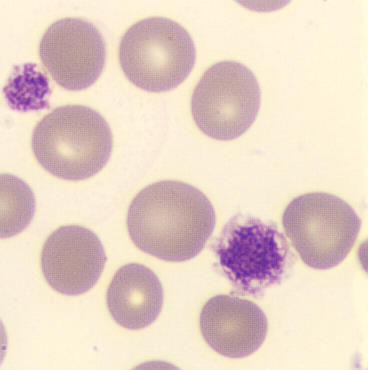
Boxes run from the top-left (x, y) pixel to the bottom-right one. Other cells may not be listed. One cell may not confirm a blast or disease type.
Stained blood film.
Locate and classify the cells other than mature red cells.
Giant platelet: (210, 211) to (292, 296)